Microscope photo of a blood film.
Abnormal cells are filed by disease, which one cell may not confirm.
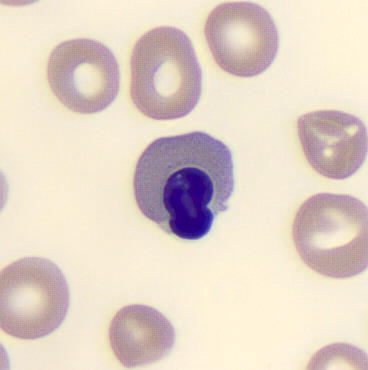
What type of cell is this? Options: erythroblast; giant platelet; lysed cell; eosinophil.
The cell is an erythroblast.